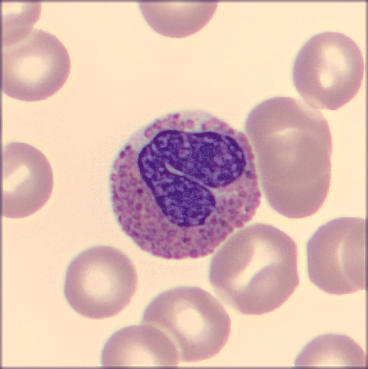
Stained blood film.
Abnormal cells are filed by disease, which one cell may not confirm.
Eosinophil.